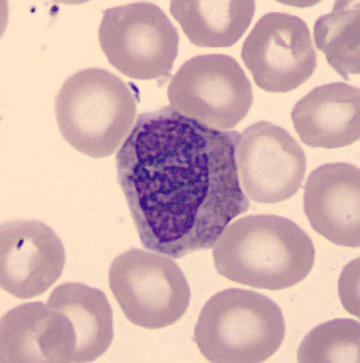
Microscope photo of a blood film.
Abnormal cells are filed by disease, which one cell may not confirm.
Myelocyte.